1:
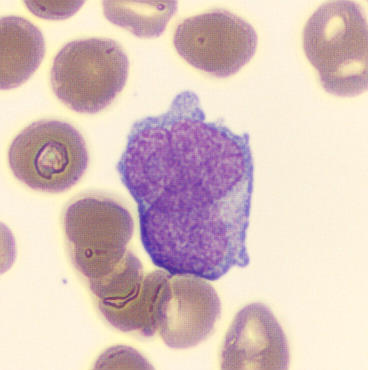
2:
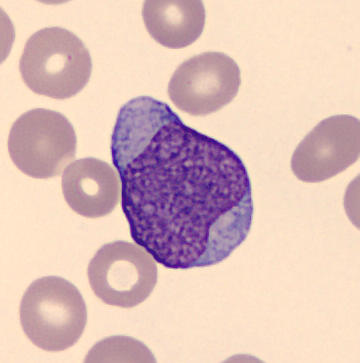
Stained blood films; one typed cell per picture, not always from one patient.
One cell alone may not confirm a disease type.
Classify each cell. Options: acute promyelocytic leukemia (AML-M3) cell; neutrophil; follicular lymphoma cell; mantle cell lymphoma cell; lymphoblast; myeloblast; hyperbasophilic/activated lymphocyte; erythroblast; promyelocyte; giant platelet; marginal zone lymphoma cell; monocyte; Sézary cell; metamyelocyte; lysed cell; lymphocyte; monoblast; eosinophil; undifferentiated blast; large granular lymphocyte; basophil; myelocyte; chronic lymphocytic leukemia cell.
1: acute promyelocytic leukemia (AML-M3) cell
2: myeloblast